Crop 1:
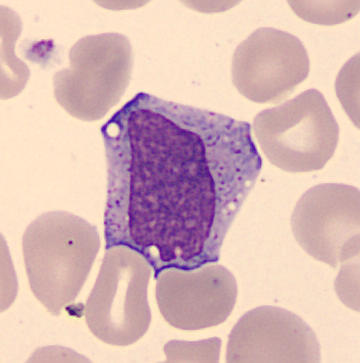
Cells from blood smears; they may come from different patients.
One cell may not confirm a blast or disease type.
Large granular lymphocyte.
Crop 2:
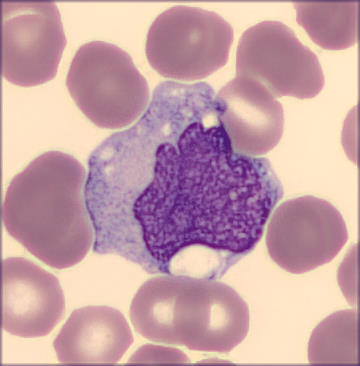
Monocyte.
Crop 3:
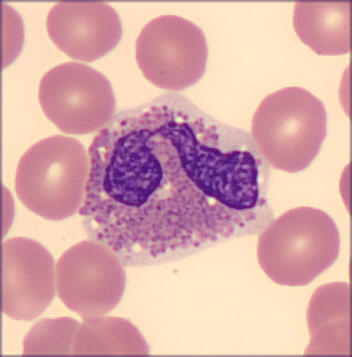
Eosinophil.
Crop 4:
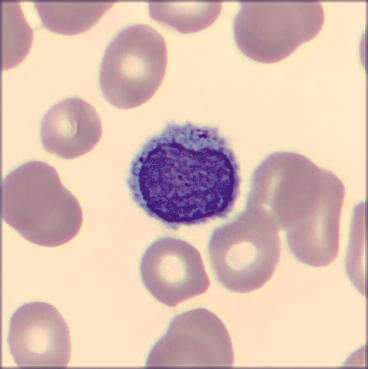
Large granular lymphocyte.